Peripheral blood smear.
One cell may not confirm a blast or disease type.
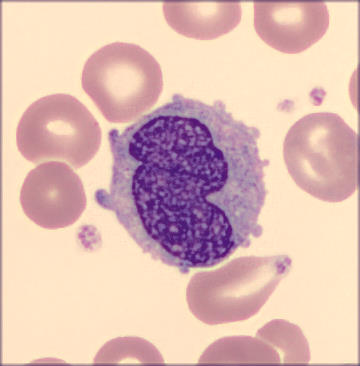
Monocyte.